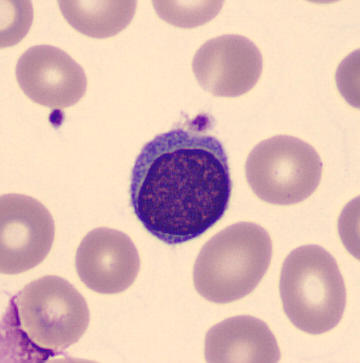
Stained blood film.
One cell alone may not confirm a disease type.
This is a lymphocyte.